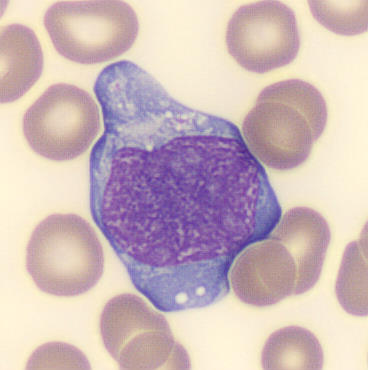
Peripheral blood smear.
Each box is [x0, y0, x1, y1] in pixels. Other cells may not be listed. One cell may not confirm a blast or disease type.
[87, 62, 282, 319]: hyperbasophilic/activated lymphocyte